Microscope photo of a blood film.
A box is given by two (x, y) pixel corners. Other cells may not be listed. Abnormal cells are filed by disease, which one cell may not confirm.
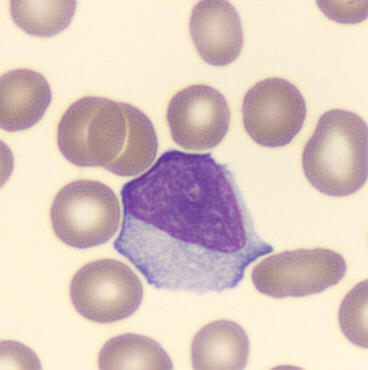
Hyperbasophilic/activated lymphocyte: (111, 146)-(270, 297)